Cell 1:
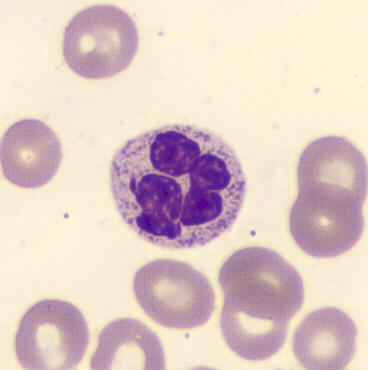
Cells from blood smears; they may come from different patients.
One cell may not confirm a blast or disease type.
Neutrophil.
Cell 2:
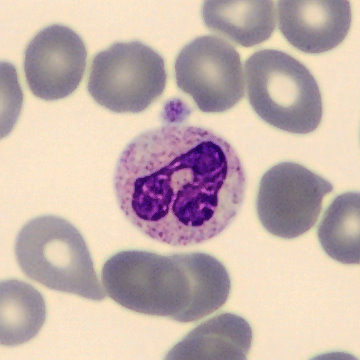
Neutrophil.
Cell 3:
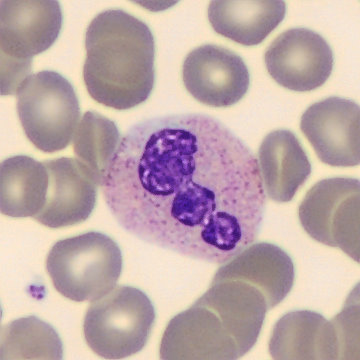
Neutrophil.
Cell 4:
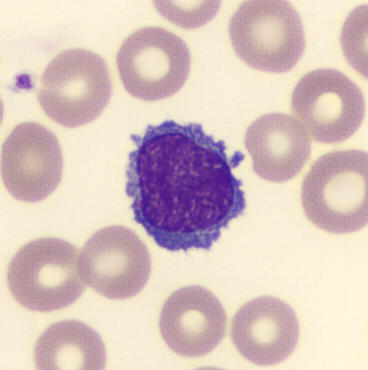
Hyperbasophilic/activated lymphocyte.